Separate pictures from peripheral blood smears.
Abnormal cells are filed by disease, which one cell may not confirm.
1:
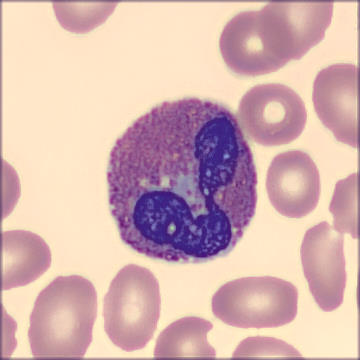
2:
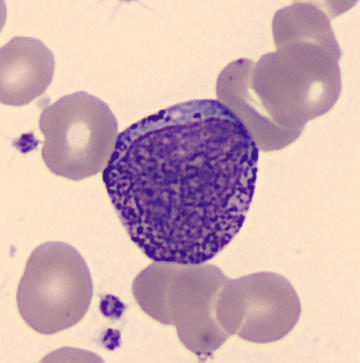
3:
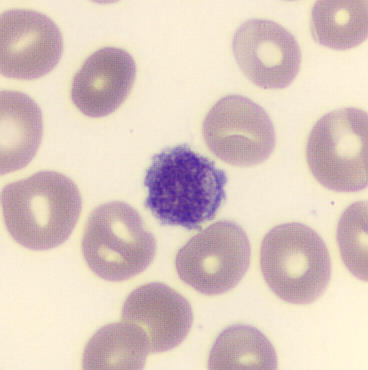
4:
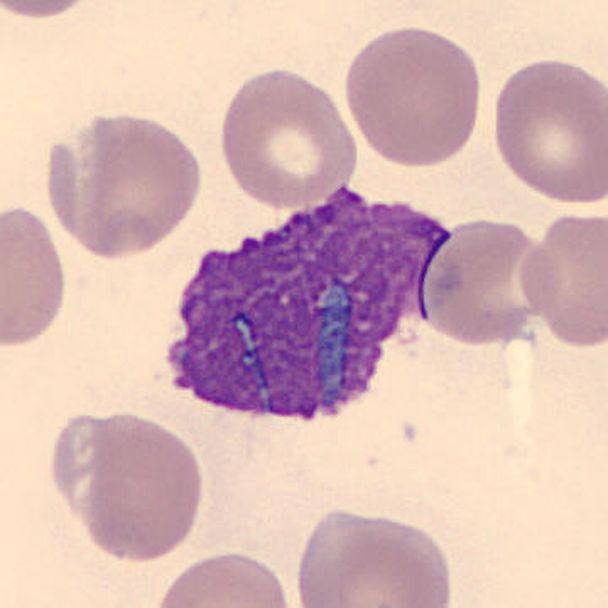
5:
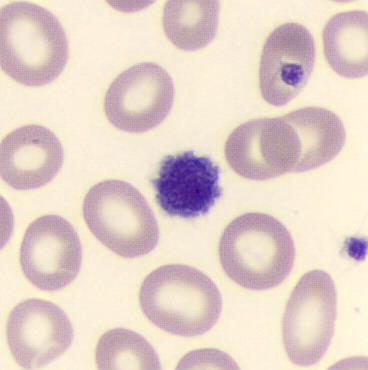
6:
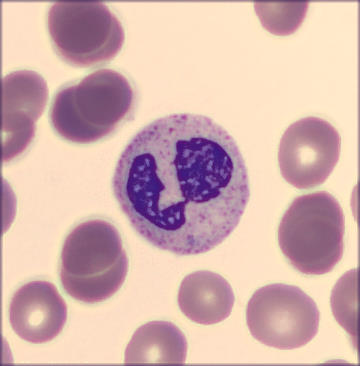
1: eosinophil
2: promyelocyte
3: giant platelet
4: lysed cell
5: giant platelet
6: neutrophil